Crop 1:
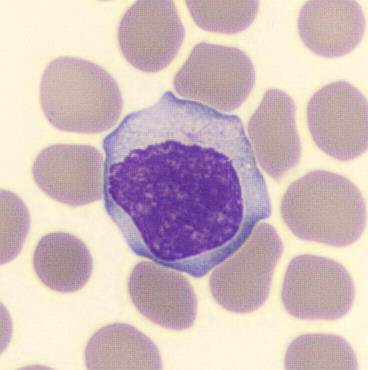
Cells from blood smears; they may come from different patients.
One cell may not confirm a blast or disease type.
Hyperbasophilic/activated lymphocyte.
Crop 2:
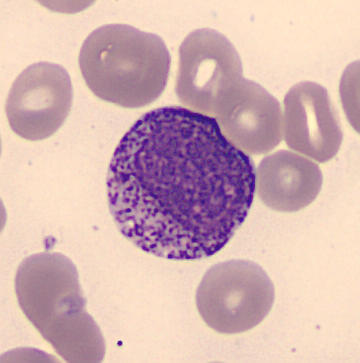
Promyelocyte.
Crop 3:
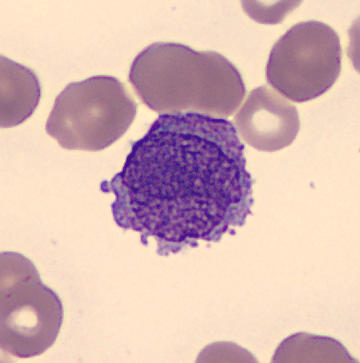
Acute promyelocytic leukemia (AML-M3) cell.
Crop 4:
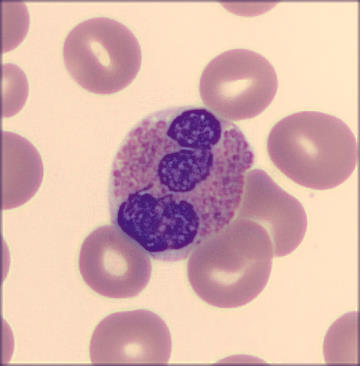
Eosinophil.
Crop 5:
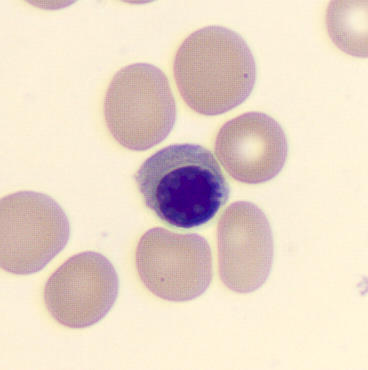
Erythroblast.
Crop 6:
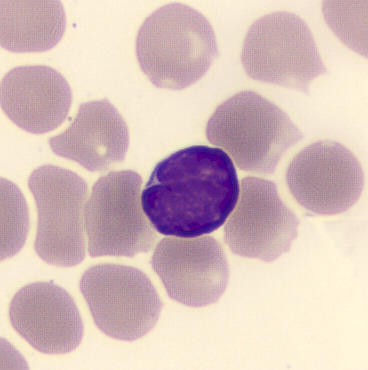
Follicular lymphoma cell.